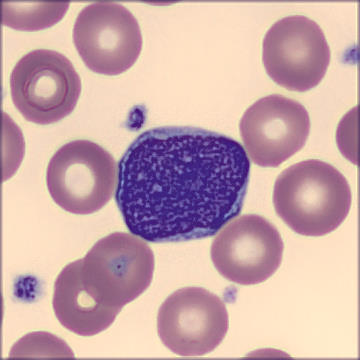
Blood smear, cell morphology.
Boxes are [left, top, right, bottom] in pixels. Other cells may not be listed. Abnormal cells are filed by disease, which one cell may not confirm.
[114, 122, 252, 245]: undifferentiated blast